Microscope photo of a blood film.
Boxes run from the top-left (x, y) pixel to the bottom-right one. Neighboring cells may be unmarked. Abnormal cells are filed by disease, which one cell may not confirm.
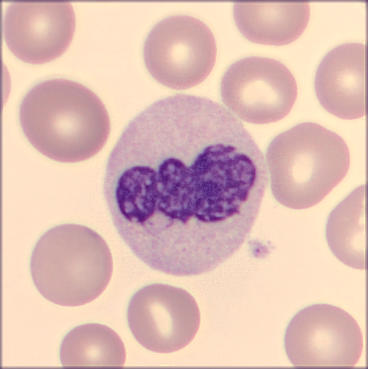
(102, 95) to (268, 277): neutrophil